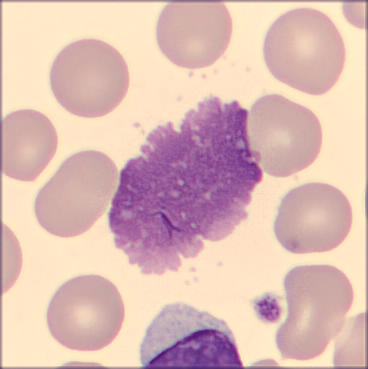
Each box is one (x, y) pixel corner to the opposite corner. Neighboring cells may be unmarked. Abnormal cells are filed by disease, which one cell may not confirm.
Blood smear, cell morphology.
Lysed cell: (107, 99) to (260, 276)